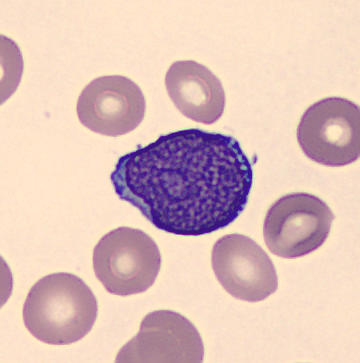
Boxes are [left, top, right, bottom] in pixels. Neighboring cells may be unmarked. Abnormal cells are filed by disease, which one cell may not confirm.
Blood smear, cell morphology.
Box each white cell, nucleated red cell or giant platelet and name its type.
Lymphoblast: [110, 126, 255, 237]